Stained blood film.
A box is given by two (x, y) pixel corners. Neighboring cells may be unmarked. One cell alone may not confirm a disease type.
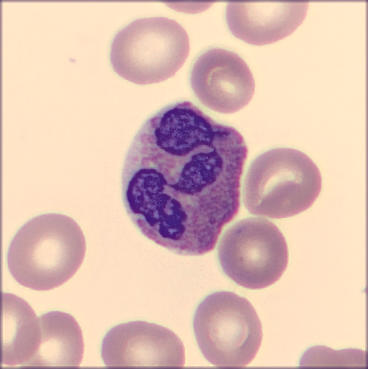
(119, 100)-(247, 257): eosinophil